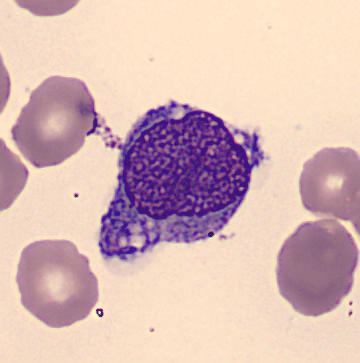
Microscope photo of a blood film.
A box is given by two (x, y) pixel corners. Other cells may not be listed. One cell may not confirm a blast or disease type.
(93, 98)-(258, 278): monoblast